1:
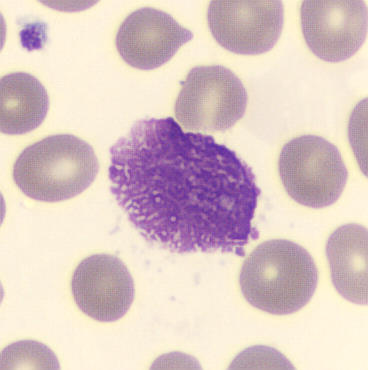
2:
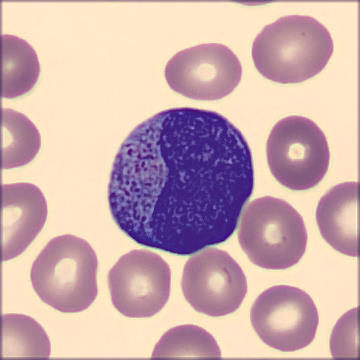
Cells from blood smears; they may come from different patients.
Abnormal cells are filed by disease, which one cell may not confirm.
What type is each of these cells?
1: lysed cell
2: acute promyelocytic leukemia (AML-M3) cell